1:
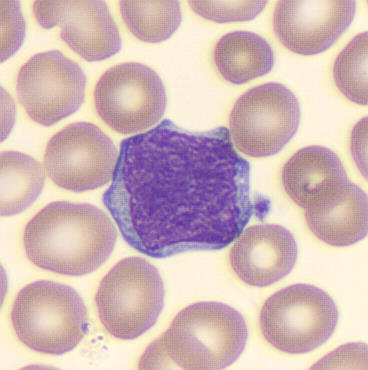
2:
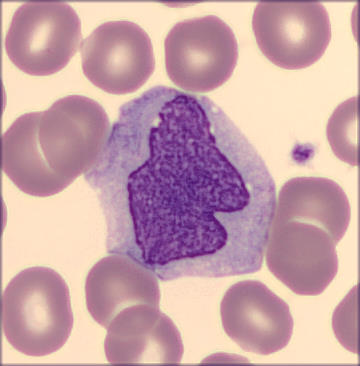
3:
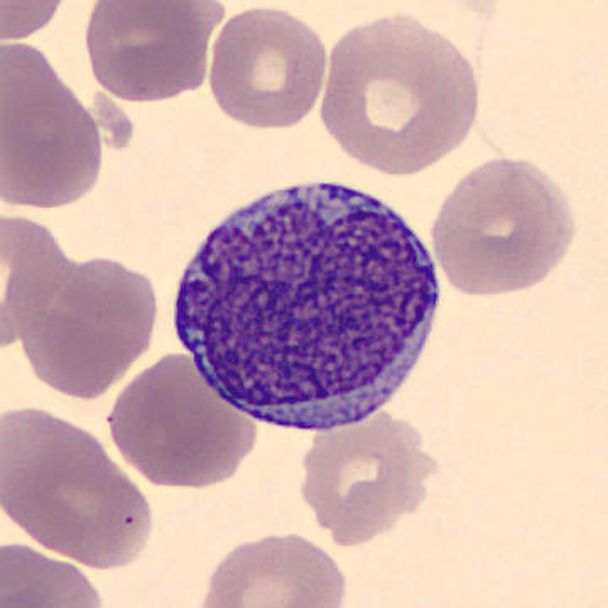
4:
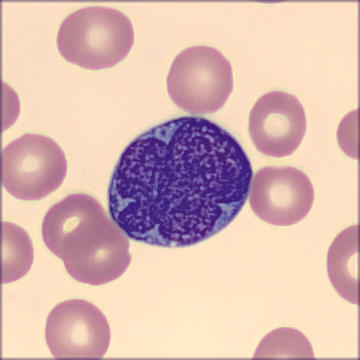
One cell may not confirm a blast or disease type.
Separate pictures from peripheral blood smears.
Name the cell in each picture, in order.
1: mantle cell lymphoma cell
2: monocyte
3: myeloblast
4: acute promyelocytic leukemia (AML-M3) cell